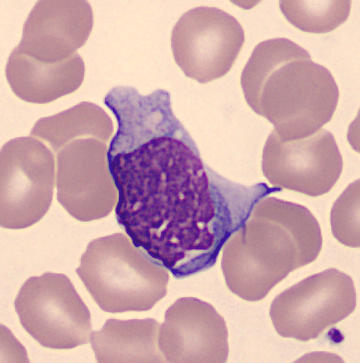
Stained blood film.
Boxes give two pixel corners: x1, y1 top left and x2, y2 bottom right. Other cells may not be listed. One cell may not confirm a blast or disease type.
x1=105 y1=87 x2=240 y2=282: hyperbasophilic/activated lymphocyte